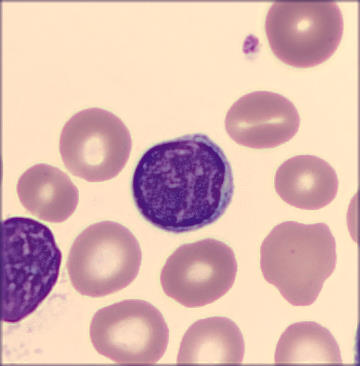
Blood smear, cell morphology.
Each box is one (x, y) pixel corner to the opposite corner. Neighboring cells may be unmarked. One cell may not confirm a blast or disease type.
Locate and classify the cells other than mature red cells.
Lysed cell: (0, 187) to (56, 331)
Chronic lymphocytic leukemia cell: (129, 131) to (235, 235)